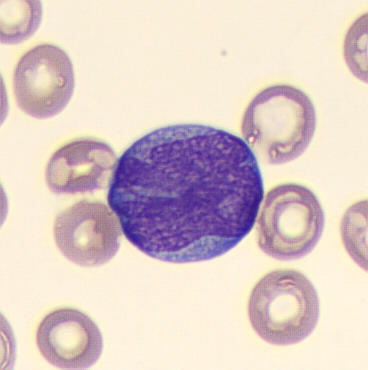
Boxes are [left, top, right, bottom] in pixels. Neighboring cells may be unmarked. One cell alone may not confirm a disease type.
Stained blood film.
[105, 118, 266, 266]: acute promyelocytic leukemia (AML-M3) cell